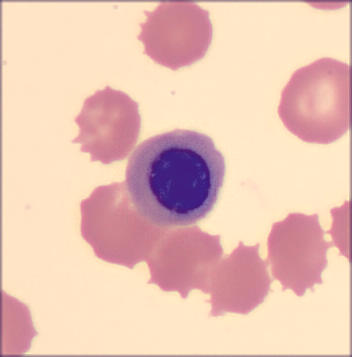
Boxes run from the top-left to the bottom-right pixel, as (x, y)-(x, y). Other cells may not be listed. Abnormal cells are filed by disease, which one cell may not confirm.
Peripheral blood smear.
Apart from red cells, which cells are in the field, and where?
Erythroblast: (125, 128)-(227, 227)